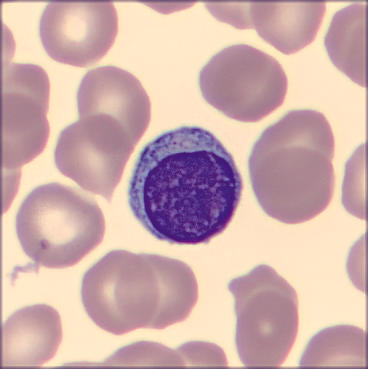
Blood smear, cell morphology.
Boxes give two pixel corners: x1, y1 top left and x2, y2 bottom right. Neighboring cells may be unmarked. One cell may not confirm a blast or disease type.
x1=127 y1=124 x2=243 y2=246: lymphocyte